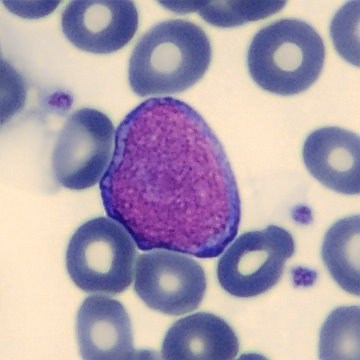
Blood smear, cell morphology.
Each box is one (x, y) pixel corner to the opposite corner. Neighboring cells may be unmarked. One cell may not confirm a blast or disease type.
Undifferentiated blast: (97, 96) to (243, 259)